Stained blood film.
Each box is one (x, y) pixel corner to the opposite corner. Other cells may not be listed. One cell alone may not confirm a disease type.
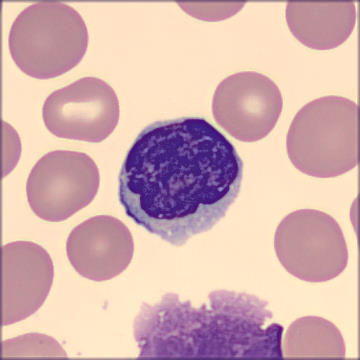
Chronic lymphocytic leukemia cell: (117, 116) to (245, 245)
Lysed cell: (119, 284) to (263, 360)